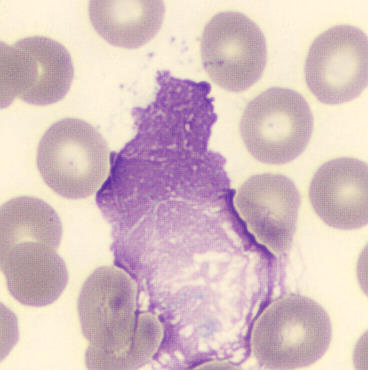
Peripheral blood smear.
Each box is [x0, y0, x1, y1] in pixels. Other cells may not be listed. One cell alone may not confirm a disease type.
Lysed cell: [97, 76, 255, 346]